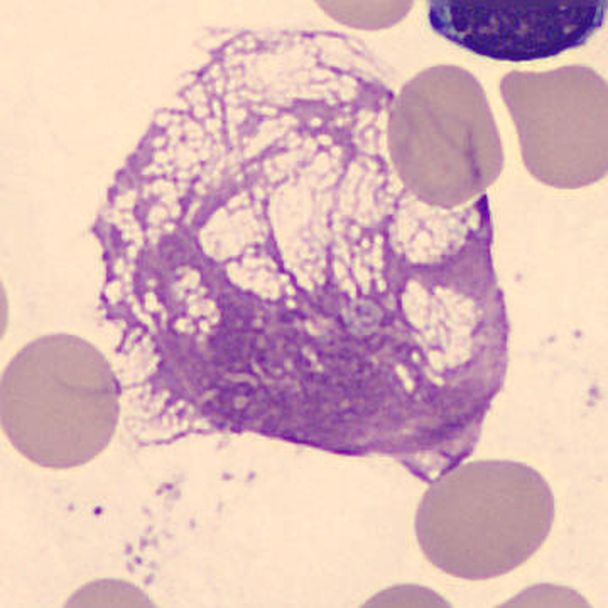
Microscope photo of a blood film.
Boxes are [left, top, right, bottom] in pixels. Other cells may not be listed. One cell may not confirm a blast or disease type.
[93, 24, 514, 475]: lysed cell